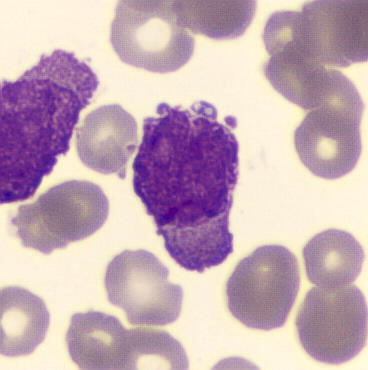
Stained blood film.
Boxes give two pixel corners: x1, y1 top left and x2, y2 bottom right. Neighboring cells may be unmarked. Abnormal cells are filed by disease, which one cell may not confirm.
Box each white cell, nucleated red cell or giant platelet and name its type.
Acute promyelocytic leukemia (AML-M3) cell: x1=4 y1=34 x2=127 y2=212
Acute promyelocytic leukemia (AML-M3) cell: x1=130 y1=99 x2=243 y2=274